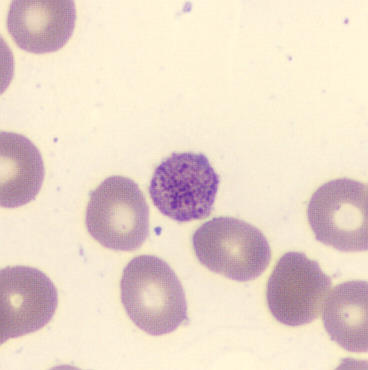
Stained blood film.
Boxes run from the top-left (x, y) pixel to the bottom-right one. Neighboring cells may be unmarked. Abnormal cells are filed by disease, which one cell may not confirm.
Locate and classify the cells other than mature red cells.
Giant platelet: (147, 149) to (224, 222)